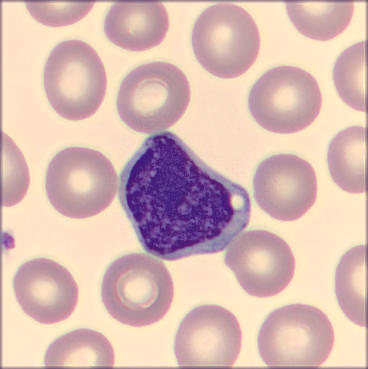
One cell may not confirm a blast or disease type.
Peripheral blood smear.
This is a chronic lymphocytic leukemia cell.